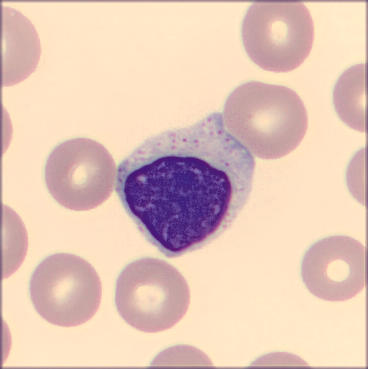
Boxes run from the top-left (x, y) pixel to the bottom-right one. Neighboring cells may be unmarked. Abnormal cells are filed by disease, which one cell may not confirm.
Peripheral blood smear.
Large granular lymphocyte: (116, 114) to (255, 259)